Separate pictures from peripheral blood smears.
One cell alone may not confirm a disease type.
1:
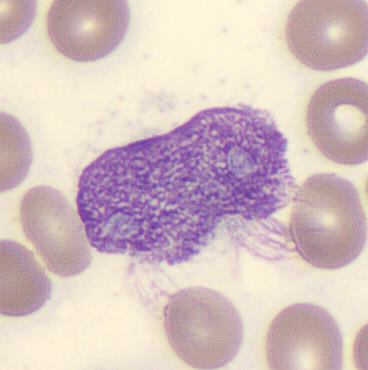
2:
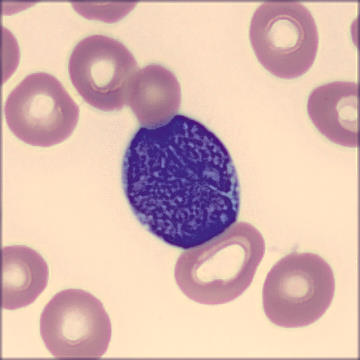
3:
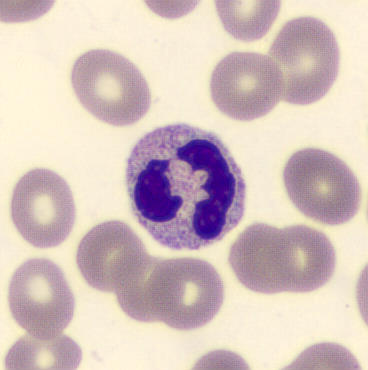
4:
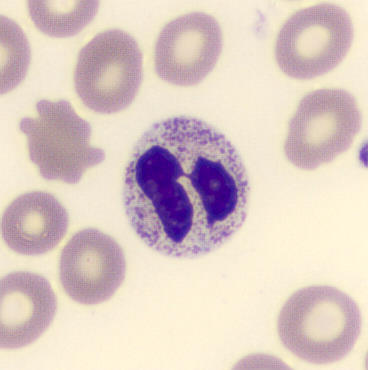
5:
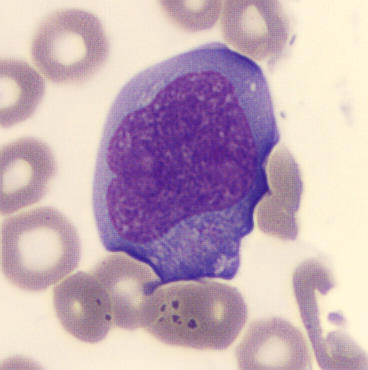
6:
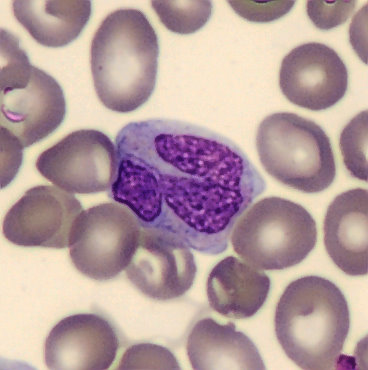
1: lysed cell
2: undifferentiated blast
3: neutrophil
4: neutrophil
5: hyperbasophilic/activated lymphocyte
6: monocyte